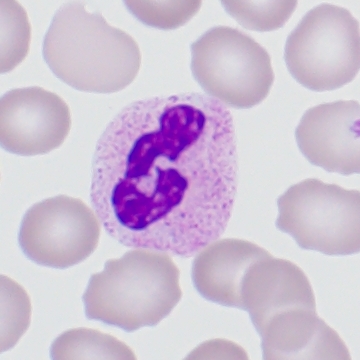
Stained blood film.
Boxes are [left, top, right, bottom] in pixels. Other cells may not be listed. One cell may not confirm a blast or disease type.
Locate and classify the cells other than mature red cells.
Neutrophil: [86, 87, 245, 259]